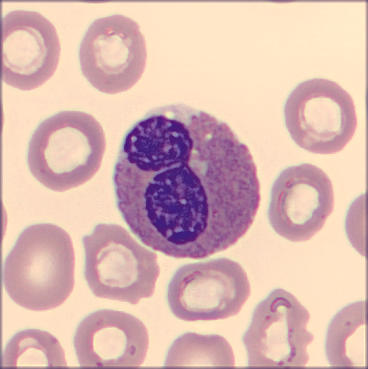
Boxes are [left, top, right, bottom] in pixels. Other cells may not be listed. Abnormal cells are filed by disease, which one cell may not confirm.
Blood smear, cell morphology.
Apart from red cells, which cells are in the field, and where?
Eosinophil: [110, 101, 260, 260]